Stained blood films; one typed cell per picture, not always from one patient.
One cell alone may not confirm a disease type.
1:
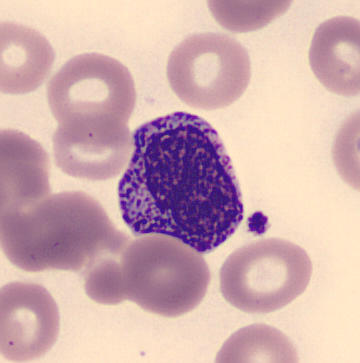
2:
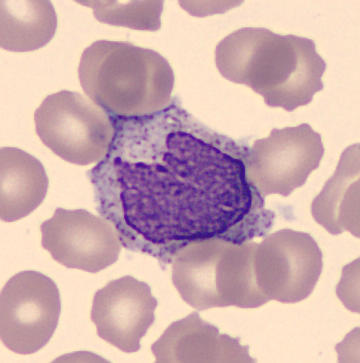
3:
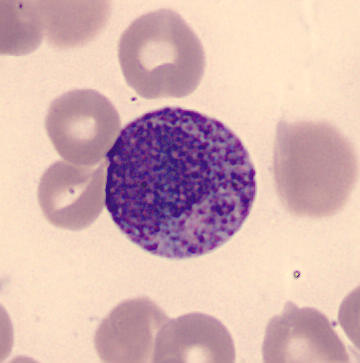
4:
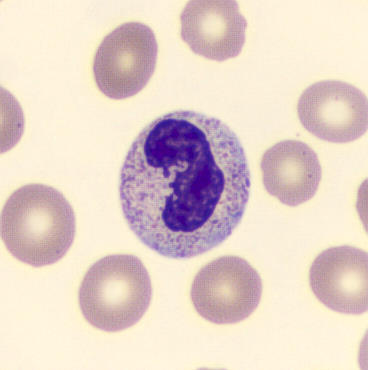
1: myelocyte
2: promyelocyte
3: promyelocyte
4: neutrophil